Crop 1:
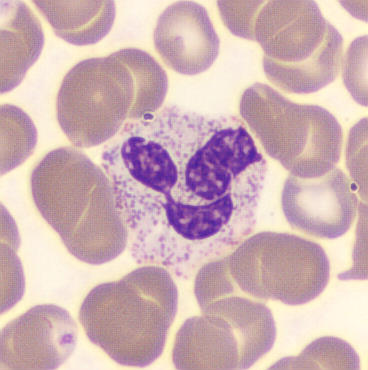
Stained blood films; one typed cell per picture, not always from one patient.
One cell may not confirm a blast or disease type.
Neutrophil.
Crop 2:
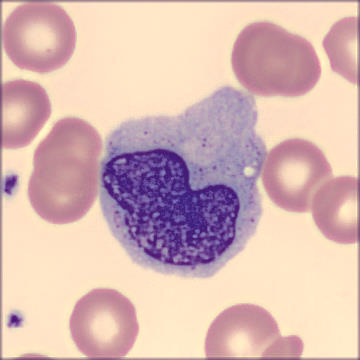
Monocyte.